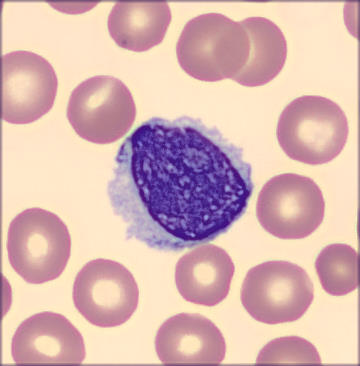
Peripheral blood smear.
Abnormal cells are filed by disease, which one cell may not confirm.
Marginal zone lymphoma cell.